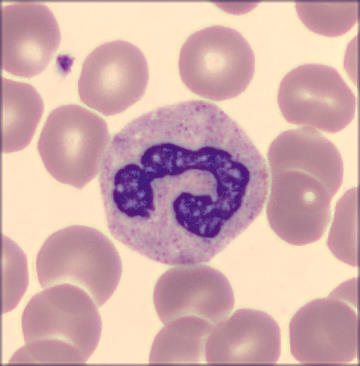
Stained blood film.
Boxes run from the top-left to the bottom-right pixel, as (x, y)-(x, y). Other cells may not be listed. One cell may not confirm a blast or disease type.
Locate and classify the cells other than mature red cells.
Neutrophil: (99, 99)-(268, 266)